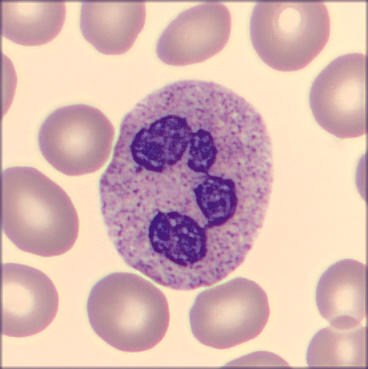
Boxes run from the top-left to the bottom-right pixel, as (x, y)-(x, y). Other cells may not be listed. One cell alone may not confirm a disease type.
Peripheral blood smear.
Neutrophil: (97, 74)-(274, 292)